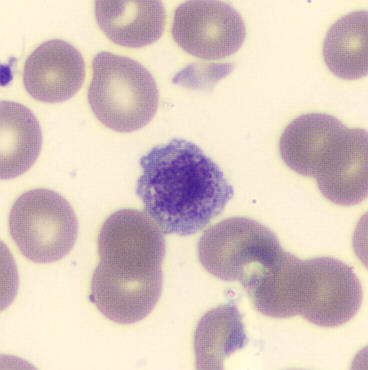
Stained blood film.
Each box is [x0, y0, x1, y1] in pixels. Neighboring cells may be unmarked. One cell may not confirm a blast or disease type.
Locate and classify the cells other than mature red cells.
Giant platelet: [134, 136, 233, 237]